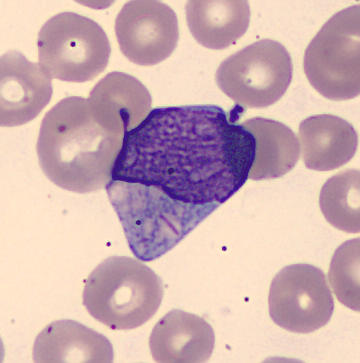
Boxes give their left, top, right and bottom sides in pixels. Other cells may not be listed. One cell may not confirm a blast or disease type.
Blood smear, cell morphology.
left=104, top=104, right=257, bottom=264: myeloblast